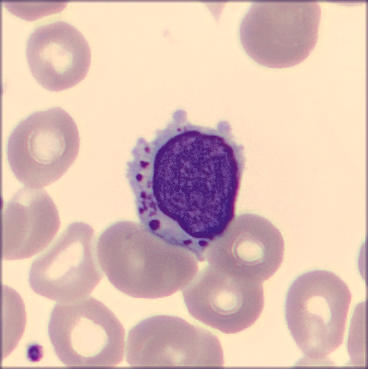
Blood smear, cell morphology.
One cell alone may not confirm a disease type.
Classified as a large granular lymphocyte.